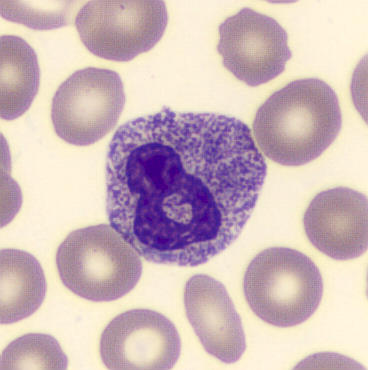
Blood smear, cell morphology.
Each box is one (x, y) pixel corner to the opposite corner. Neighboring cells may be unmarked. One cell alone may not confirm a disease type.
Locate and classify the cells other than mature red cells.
Neutrophil: (99, 104) to (269, 269)